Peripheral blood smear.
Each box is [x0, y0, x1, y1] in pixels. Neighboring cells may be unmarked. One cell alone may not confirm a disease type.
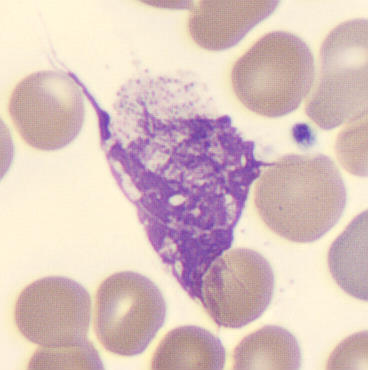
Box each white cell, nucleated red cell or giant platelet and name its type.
Lysed cell: [94, 66, 261, 311]